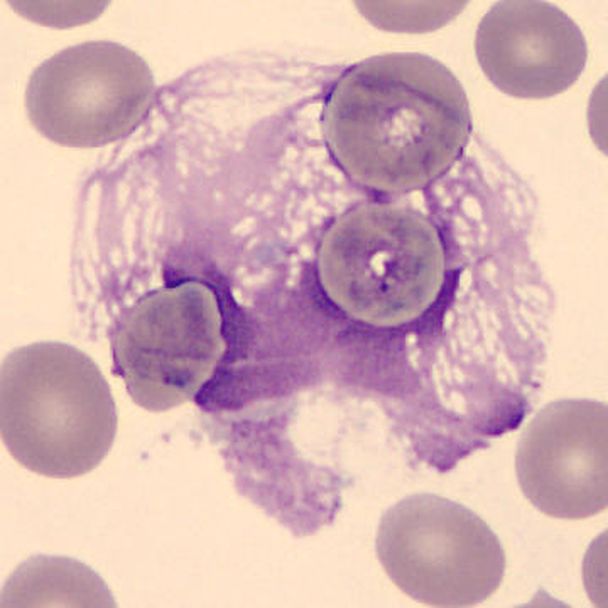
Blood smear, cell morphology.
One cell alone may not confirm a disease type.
Lysed cell.